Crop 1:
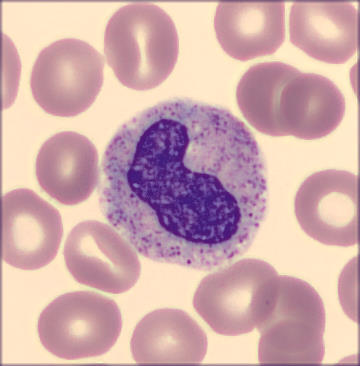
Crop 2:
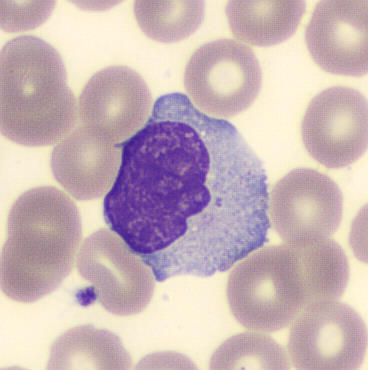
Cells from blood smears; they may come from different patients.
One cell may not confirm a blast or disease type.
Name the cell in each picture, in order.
Crop 1: neutrophil
Crop 2: hyperbasophilic/activated lymphocyte